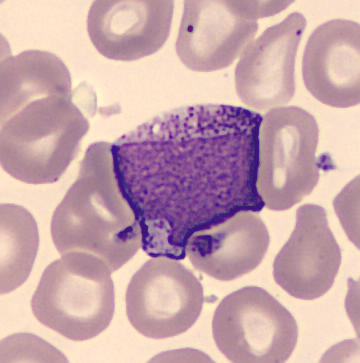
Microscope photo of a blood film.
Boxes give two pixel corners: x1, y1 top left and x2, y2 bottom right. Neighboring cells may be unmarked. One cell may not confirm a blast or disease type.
Myelocyte: x1=110 y1=102 x2=264 y2=262